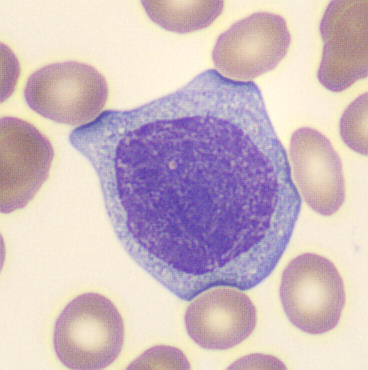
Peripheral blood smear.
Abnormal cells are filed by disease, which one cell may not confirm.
Classified as a monoblast.